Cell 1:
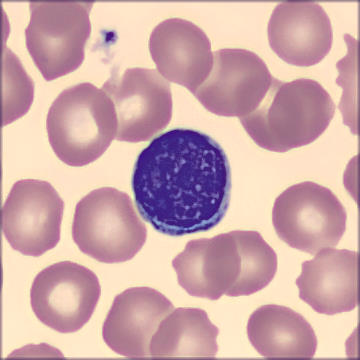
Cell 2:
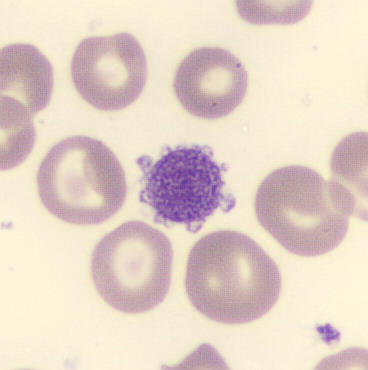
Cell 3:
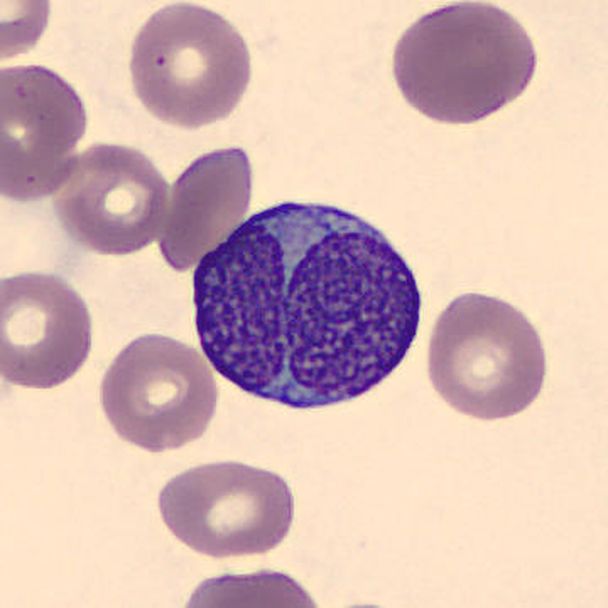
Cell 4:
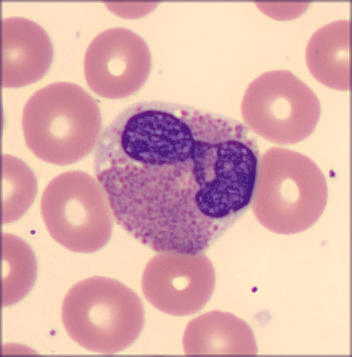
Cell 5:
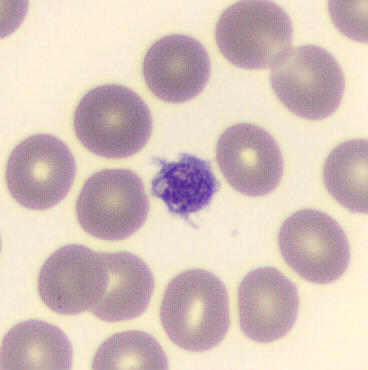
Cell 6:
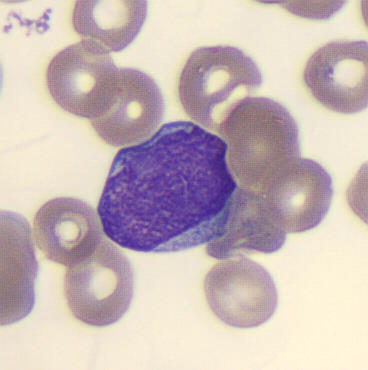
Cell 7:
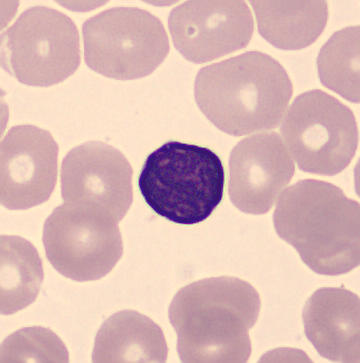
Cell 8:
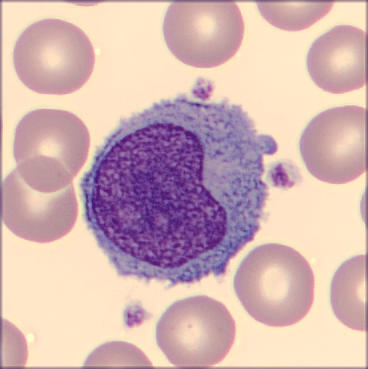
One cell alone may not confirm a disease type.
Stained blood films; one typed cell per picture, not always from one patient.
Cell 1: chronic lymphocytic leukemia cell
Cell 2: giant platelet
Cell 3: myeloblast
Cell 4: eosinophil
Cell 5: giant platelet
Cell 6: myeloblast
Cell 7: follicular lymphoma cell
Cell 8: marginal zone lymphoma cell